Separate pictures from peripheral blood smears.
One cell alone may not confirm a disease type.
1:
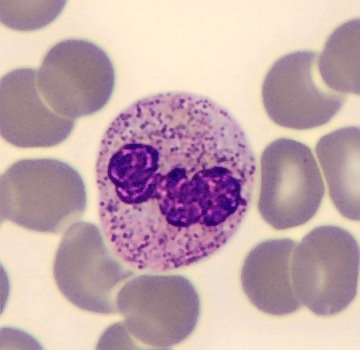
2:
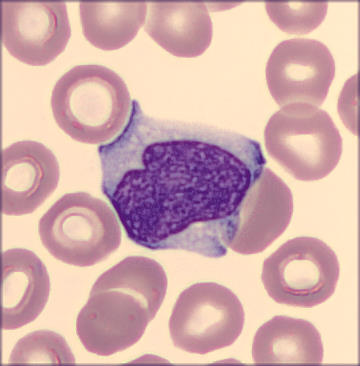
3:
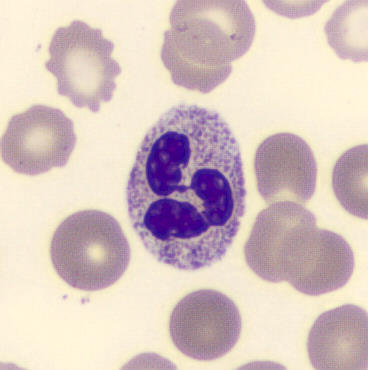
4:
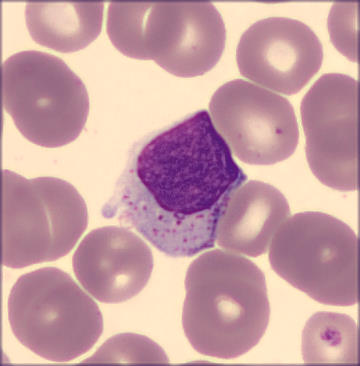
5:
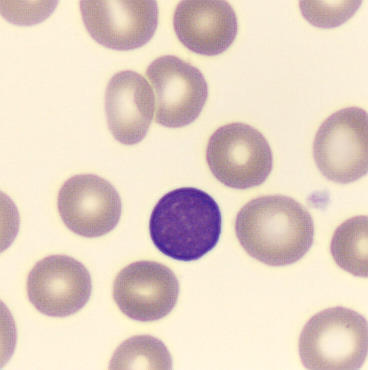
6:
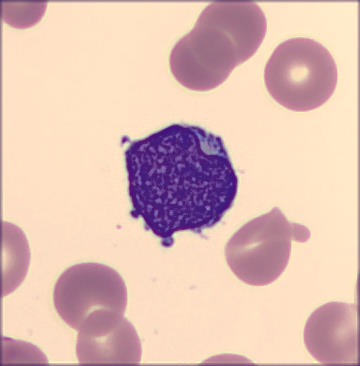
1: neutrophil
2: hyperbasophilic/activated lymphocyte
3: neutrophil
4: large granular lymphocyte
5: follicular lymphoma cell
6: lymphoblast